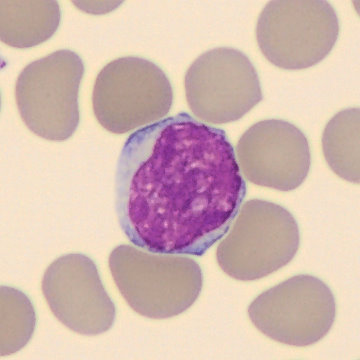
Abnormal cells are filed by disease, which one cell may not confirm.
Microscope photo of a blood film.
Cell type: chronic lymphocytic leukemia cell.